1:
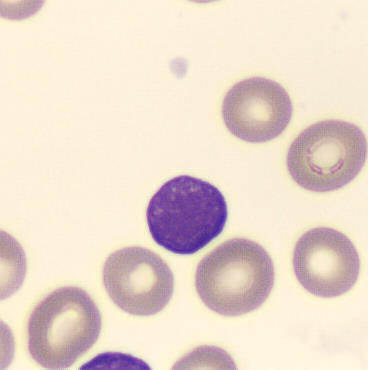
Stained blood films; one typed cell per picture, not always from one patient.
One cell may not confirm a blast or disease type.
Follicular lymphoma cell.
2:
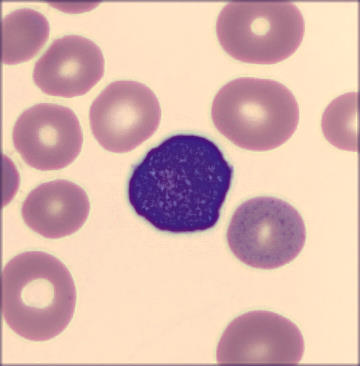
Lymphoblast.
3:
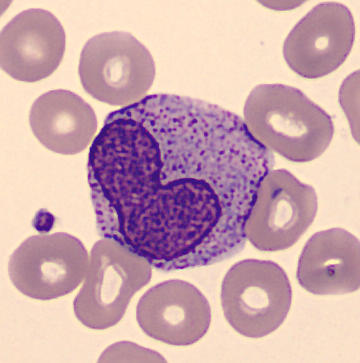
Metamyelocyte.
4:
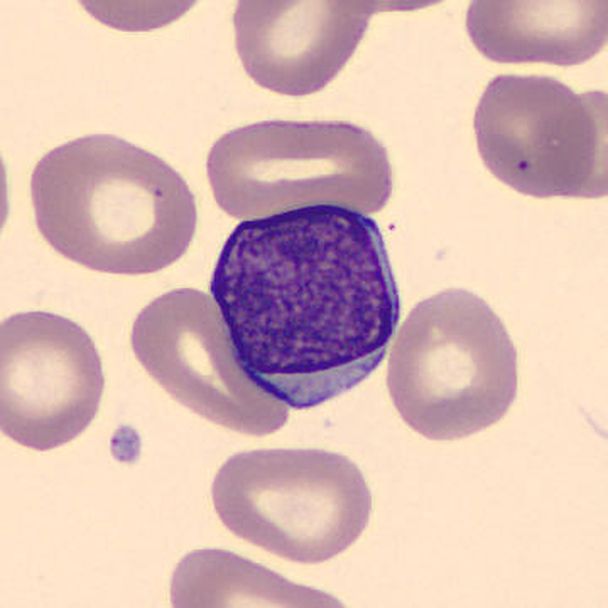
Undifferentiated blast.
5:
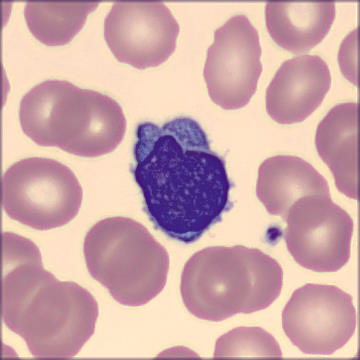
Lymphocyte.
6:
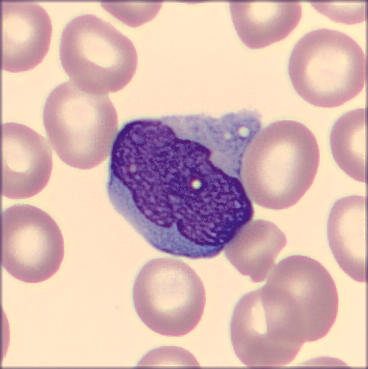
Lymphoblast.